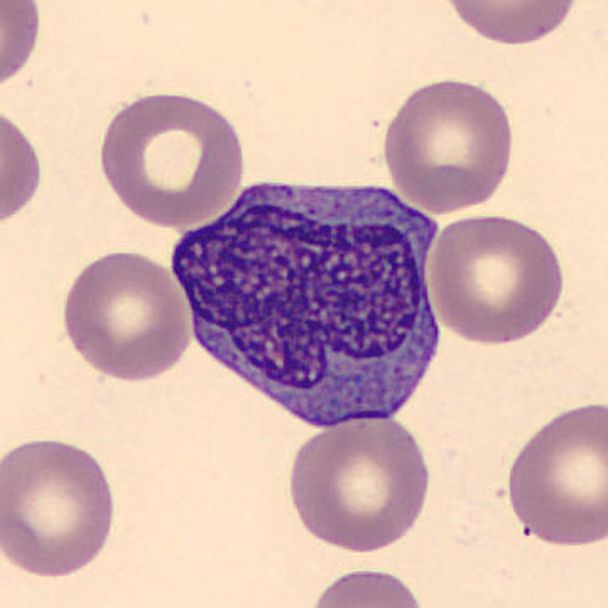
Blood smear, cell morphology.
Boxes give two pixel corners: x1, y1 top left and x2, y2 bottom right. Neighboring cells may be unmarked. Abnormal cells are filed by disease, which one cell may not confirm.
Monocyte: x1=172 y1=175 x2=447 y2=428